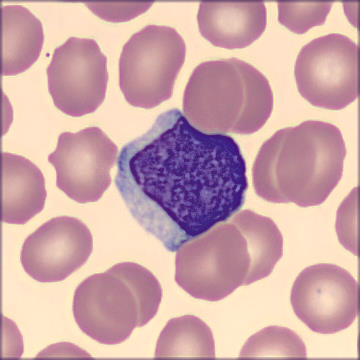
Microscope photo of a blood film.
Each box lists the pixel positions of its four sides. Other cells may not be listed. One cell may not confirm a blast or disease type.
left=115, top=108, right=249, bottom=252: chronic lymphocytic leukemia cell